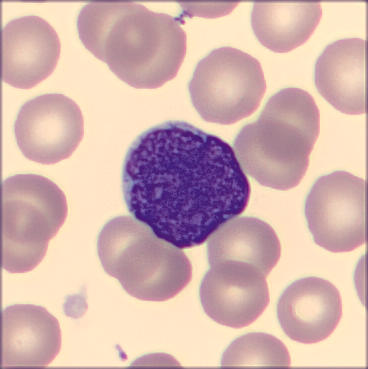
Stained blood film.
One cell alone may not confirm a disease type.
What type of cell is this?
The cell is a lymphoblast.